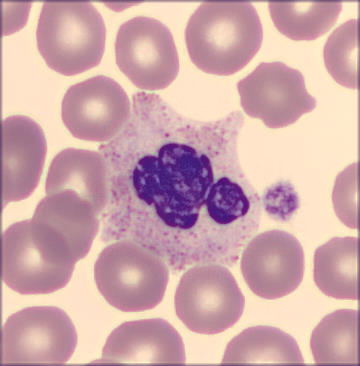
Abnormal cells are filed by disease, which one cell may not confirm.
Stained blood film.
Classified as a neutrophil.